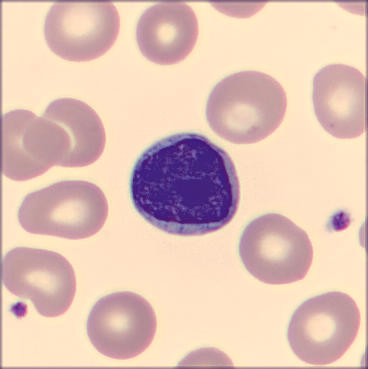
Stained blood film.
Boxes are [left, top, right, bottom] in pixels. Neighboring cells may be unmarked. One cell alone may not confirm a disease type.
Chronic lymphocytic leukemia cell: [128, 130, 241, 237]